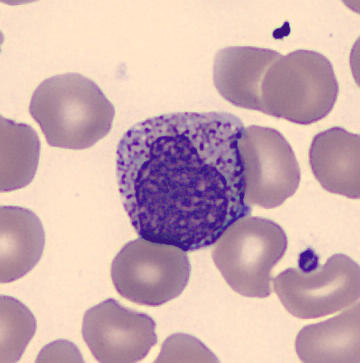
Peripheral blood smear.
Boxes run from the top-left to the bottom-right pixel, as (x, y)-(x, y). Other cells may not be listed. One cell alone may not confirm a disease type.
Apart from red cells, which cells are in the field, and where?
Myelocyte: (112, 108)-(256, 254)